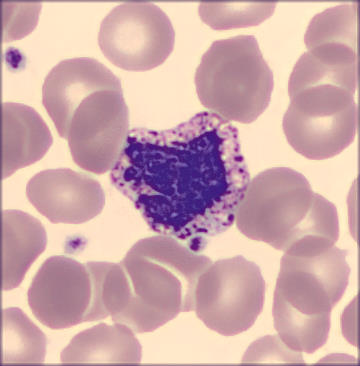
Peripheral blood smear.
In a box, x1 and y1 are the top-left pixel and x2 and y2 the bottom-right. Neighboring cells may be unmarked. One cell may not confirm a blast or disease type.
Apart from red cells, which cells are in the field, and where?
Basophil: x1=111 y1=108 x2=250 y2=244